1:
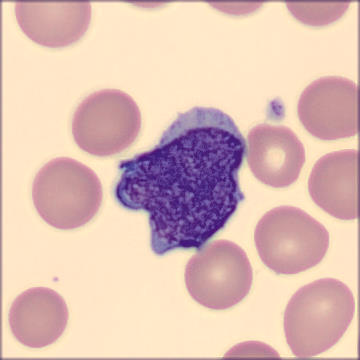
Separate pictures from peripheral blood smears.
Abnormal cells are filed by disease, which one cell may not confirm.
Undifferentiated blast.
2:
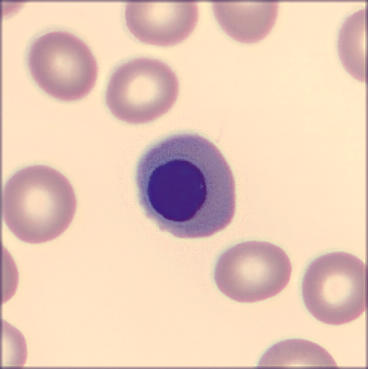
Erythroblast.